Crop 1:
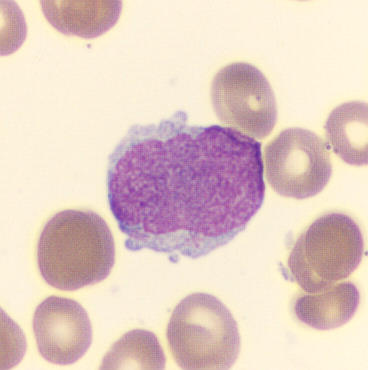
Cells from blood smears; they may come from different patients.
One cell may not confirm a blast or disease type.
Acute promyelocytic leukemia (AML-M3) cell.
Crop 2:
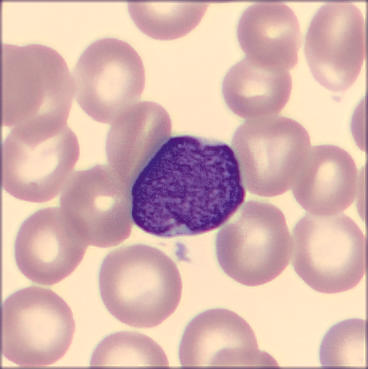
Lymphoblast.